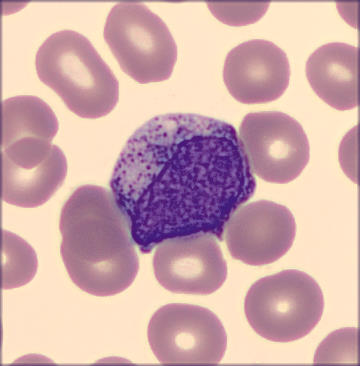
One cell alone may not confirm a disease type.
Stained blood film.
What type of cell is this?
This is a myelocyte.